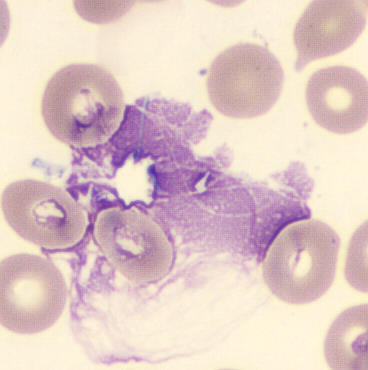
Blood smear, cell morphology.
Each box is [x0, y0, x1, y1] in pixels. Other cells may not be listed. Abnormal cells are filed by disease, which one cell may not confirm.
Lysed cell: [49, 106, 301, 275]